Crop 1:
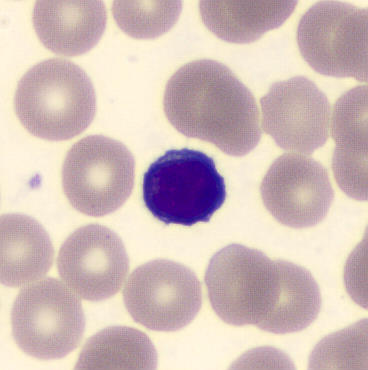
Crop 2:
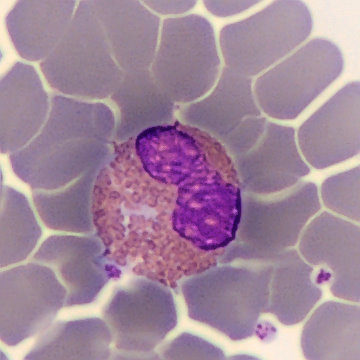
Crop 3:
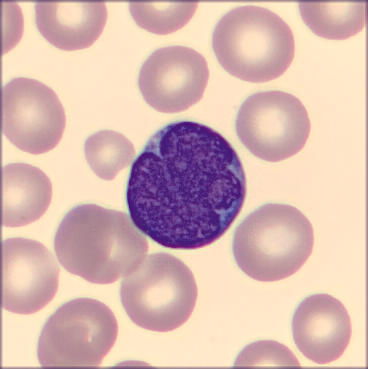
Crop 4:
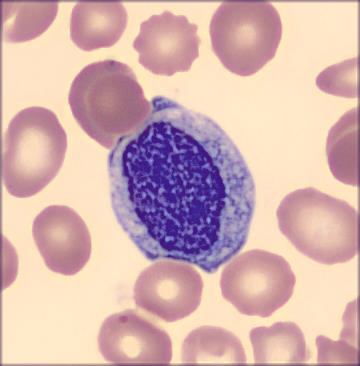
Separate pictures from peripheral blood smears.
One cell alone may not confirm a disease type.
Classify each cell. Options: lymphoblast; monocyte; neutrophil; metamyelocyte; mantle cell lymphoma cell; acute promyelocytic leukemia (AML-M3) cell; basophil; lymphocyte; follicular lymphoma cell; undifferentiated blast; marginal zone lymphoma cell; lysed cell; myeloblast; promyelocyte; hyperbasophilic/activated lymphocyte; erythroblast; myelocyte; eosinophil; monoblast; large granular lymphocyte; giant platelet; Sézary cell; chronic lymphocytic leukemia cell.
Crop 1: lymphocyte
Crop 2: eosinophil
Crop 3: lymphoblast
Crop 4: myelocyte